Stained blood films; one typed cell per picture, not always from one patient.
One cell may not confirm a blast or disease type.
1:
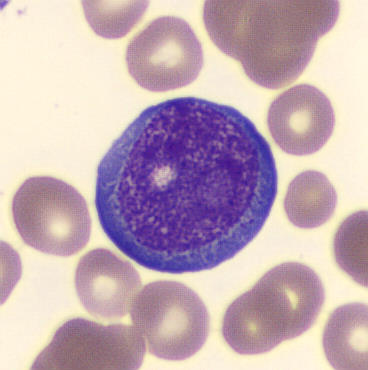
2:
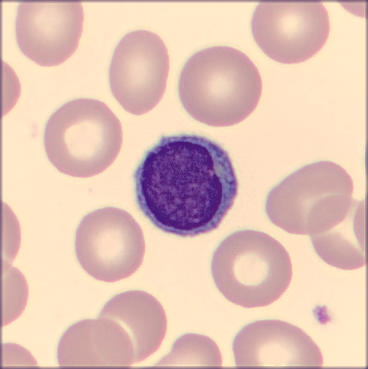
1: monoblast
2: lymphocyte